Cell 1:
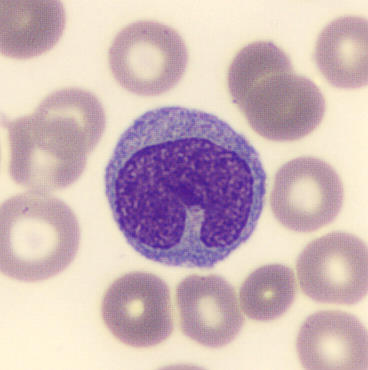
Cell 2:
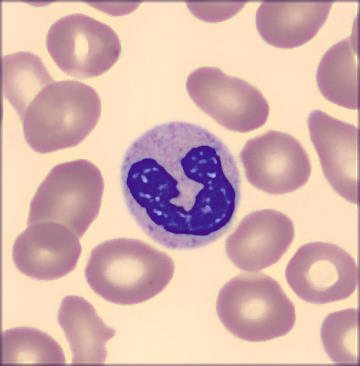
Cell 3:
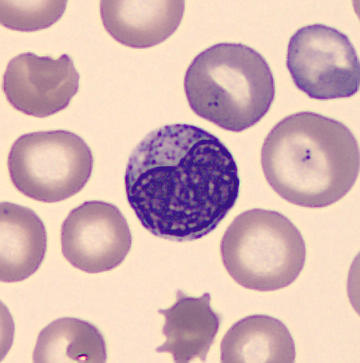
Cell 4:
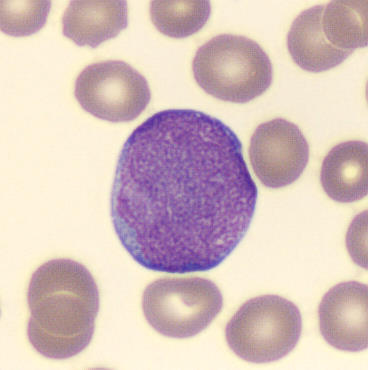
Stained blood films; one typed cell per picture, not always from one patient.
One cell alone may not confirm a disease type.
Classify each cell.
Cell 1: monocyte
Cell 2: neutrophil
Cell 3: metamyelocyte
Cell 4: undifferentiated blast